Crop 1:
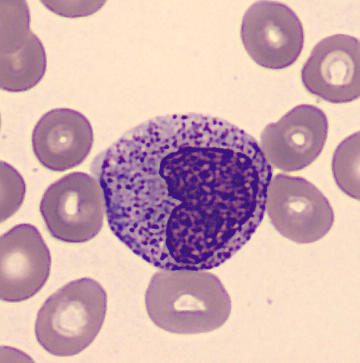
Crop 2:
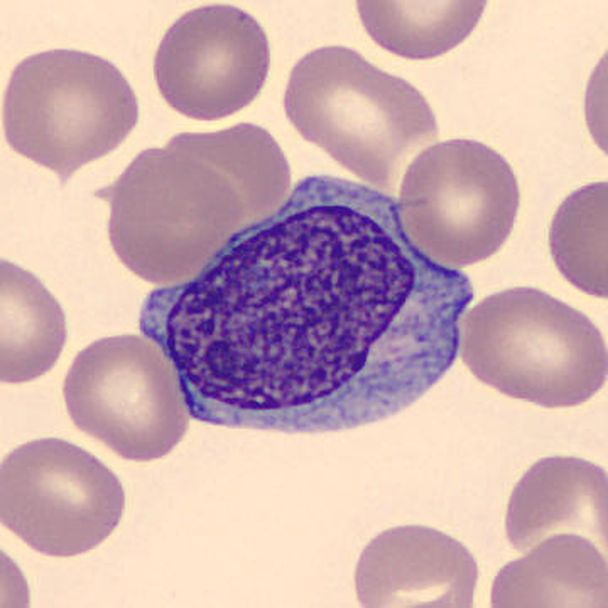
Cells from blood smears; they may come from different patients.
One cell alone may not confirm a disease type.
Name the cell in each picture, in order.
Crop 1: metamyelocyte
Crop 2: monoblast